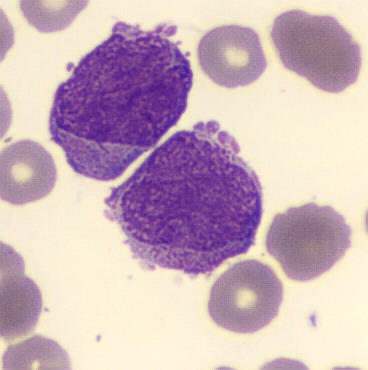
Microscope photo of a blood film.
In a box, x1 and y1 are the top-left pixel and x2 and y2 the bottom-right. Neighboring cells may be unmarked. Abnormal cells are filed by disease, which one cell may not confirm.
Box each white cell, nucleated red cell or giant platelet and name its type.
Acute promyelocytic leukemia (AML-M3) cell: x1=46 y1=19 x2=195 y2=184
Acute promyelocytic leukemia (AML-M3) cell: x1=103 y1=120 x2=265 y2=277